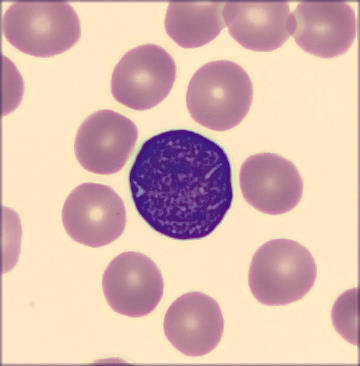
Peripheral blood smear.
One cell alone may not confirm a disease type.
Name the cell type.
Follicular lymphoma cell.